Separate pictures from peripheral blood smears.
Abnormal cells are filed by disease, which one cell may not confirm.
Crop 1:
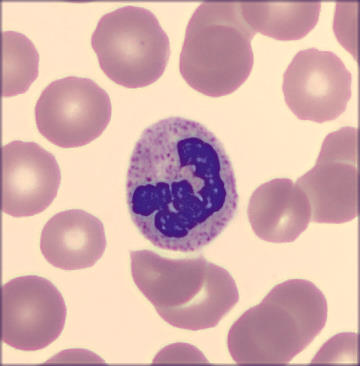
Neutrophil.
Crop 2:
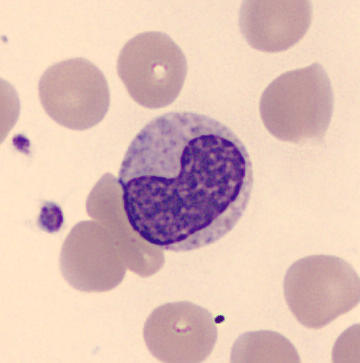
Metamyelocyte.
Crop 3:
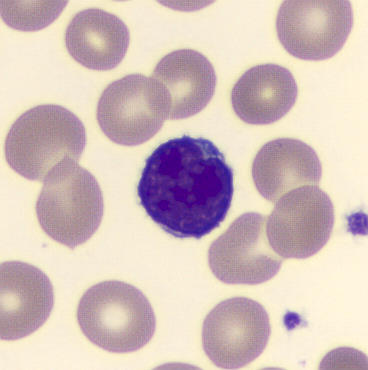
Lymphocyte.
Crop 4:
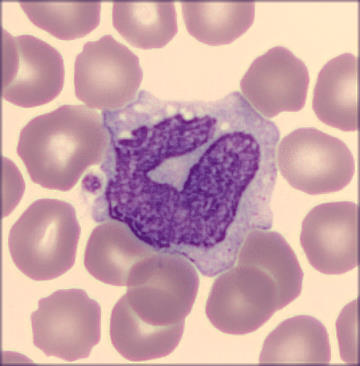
Monocyte.
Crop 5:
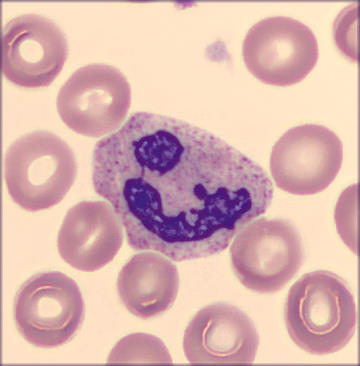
Neutrophil.
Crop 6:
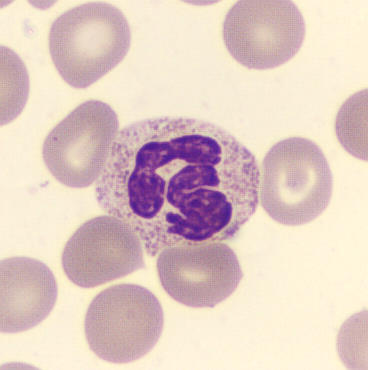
Neutrophil.